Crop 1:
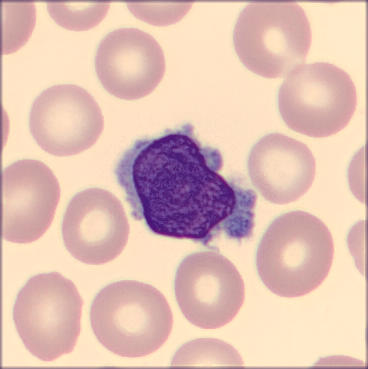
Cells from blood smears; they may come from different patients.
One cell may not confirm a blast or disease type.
Sézary cell.
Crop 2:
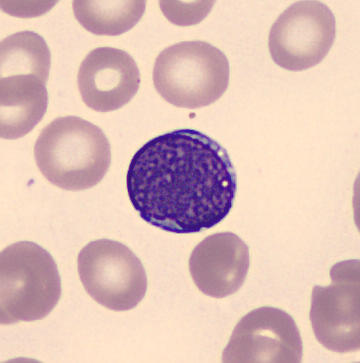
Lymphocyte.